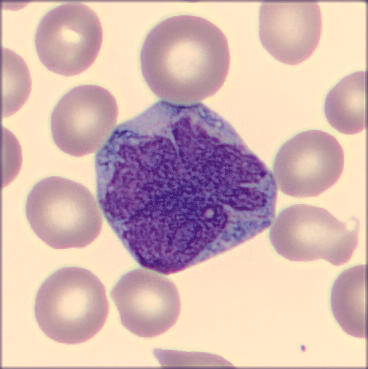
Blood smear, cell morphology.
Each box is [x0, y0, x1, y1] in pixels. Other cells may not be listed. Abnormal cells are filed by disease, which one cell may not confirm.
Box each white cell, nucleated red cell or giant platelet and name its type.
Acute promyelocytic leukemia (AML-M3) cell: [91, 97, 278, 276]